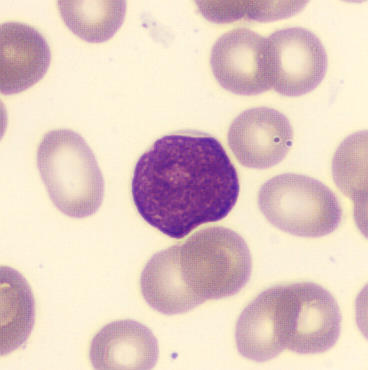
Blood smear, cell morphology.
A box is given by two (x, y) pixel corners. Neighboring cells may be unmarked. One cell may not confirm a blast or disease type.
(128, 126)-(242, 240): lymphoblast